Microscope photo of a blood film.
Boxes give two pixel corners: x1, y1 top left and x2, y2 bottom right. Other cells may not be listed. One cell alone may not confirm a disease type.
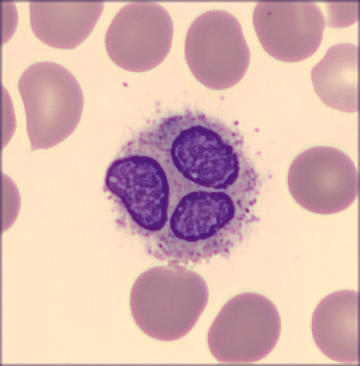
x1=102 y1=107 x2=261 y2=266: lysed cell